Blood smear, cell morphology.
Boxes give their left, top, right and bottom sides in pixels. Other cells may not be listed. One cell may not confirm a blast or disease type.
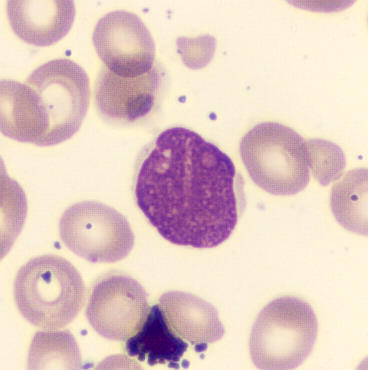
Lymphoblast: left=131, top=123, right=246, bottom=251